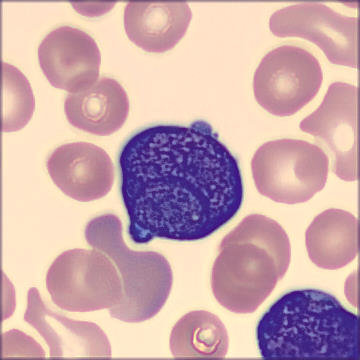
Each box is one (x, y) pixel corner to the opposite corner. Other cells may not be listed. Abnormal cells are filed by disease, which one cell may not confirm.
Microscope photo of a blood film.
(117, 118) to (246, 244): lymphoblast